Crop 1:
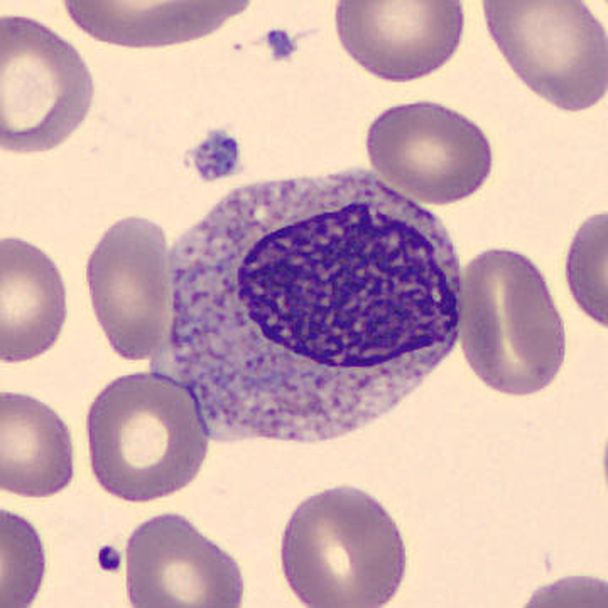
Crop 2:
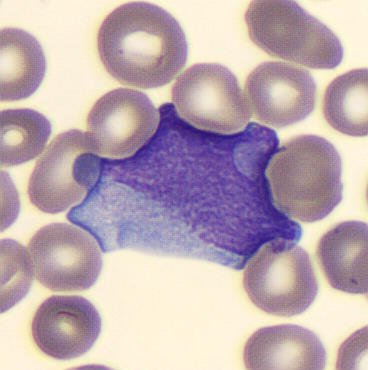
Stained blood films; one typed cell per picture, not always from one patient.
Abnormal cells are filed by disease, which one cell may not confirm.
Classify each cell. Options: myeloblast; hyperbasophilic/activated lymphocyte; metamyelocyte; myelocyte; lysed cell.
Crop 1: myelocyte
Crop 2: myeloblast